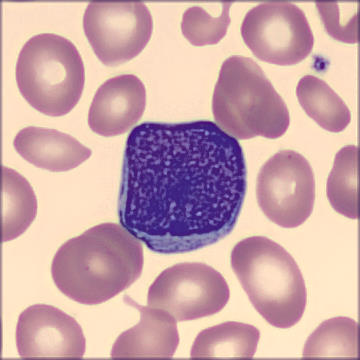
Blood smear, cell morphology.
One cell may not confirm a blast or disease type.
Undifferentiated blast.